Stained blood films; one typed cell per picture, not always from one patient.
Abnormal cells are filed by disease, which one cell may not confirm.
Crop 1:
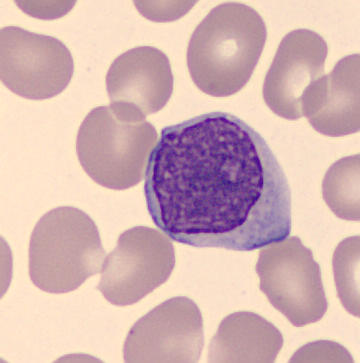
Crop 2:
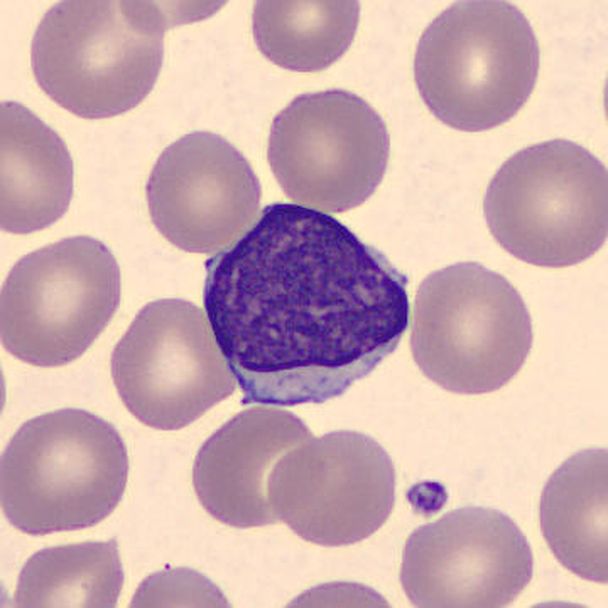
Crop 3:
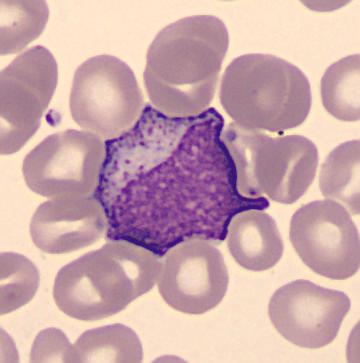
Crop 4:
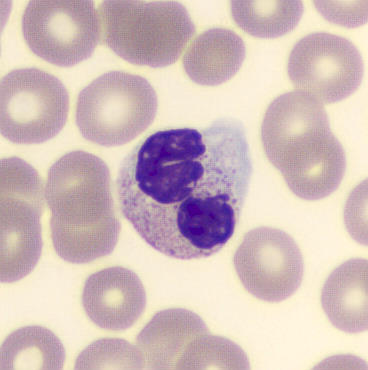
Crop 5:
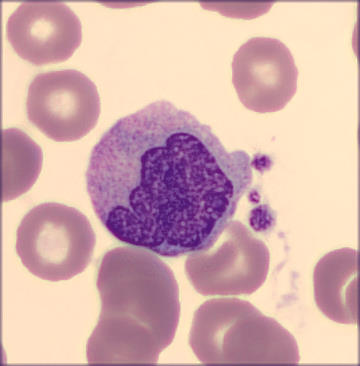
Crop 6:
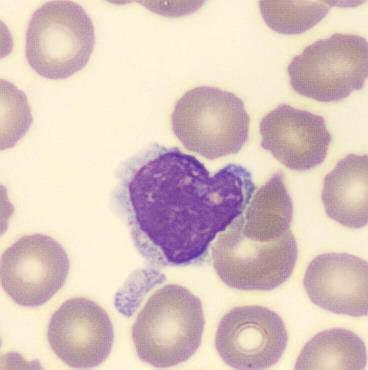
Crop 1: mantle cell lymphoma cell
Crop 2: lymphocyte
Crop 3: myelocyte
Crop 4: neutrophil
Crop 5: monocyte
Crop 6: large granular lymphocyte